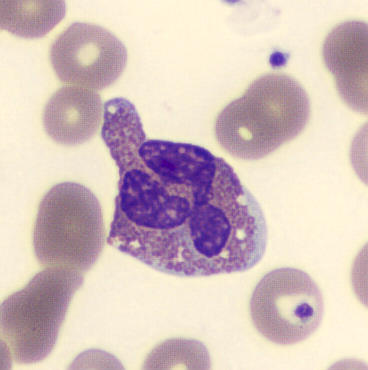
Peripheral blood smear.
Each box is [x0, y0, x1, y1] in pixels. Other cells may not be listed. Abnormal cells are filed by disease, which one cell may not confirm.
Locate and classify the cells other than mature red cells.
Eosinophil: [104, 137, 269, 279]